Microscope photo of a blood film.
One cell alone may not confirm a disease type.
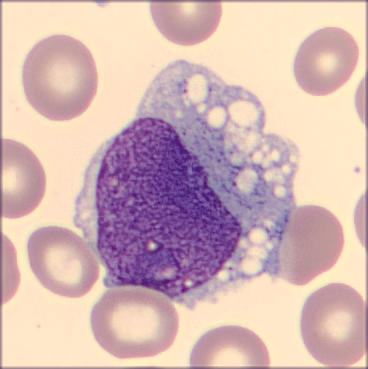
This is a monoblast.